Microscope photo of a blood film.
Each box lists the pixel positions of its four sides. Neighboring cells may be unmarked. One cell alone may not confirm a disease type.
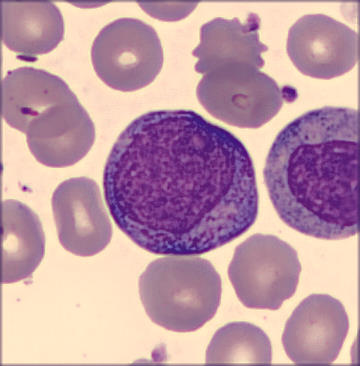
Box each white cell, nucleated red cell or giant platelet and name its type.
Promyelocyte: left=101, top=105, right=257, bottom=257
Myelocyte: left=266, top=102, right=354, bottom=239